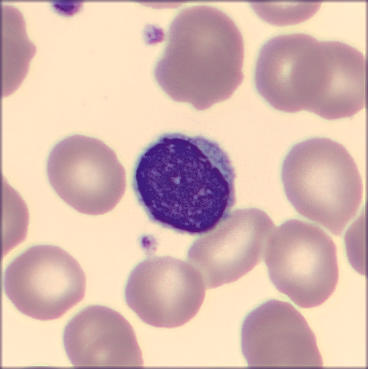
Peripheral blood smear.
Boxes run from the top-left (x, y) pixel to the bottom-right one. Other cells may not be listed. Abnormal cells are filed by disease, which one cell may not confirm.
Lymphocyte: (131, 129) to (237, 234)